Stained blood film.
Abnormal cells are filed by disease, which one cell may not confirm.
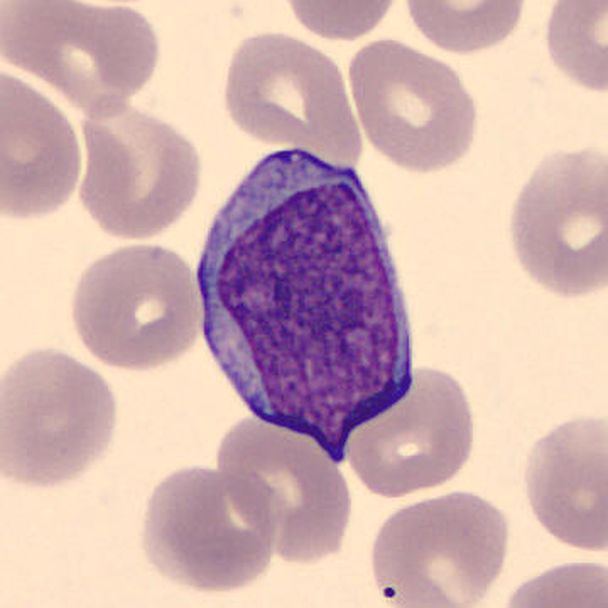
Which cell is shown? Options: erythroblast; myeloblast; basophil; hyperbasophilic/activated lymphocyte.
This is a myeloblast.